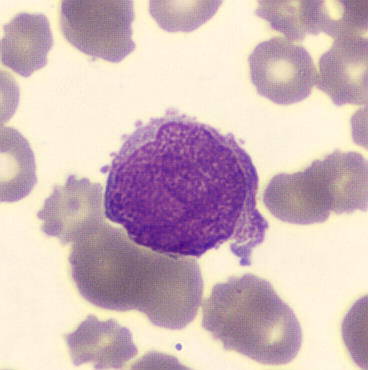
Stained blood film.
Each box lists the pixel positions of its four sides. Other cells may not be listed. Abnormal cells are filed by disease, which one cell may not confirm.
left=102, top=105, right=261, bottom=259: acute promyelocytic leukemia (AML-M3) cell